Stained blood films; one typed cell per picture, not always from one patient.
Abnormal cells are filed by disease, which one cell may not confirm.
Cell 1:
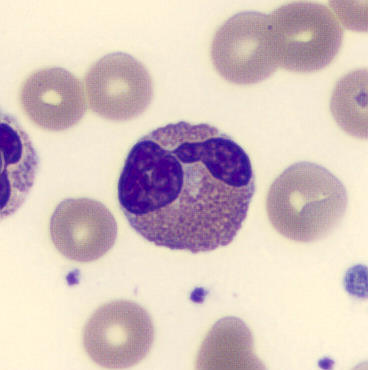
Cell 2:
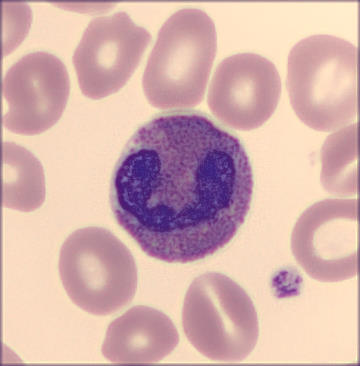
Cell 1: eosinophil
Cell 2: eosinophil